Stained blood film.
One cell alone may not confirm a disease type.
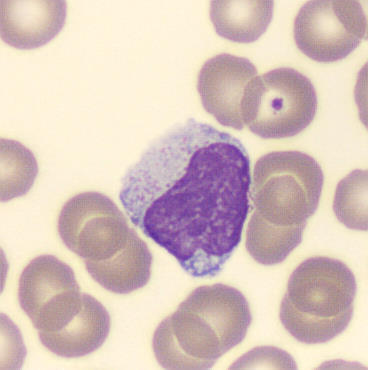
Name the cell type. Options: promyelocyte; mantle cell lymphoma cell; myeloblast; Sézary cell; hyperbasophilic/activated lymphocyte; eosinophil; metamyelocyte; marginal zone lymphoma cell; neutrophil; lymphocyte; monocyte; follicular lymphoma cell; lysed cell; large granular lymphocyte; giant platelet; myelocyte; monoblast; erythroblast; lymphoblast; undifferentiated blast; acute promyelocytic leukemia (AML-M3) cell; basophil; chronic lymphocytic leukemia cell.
Large granular lymphocyte.